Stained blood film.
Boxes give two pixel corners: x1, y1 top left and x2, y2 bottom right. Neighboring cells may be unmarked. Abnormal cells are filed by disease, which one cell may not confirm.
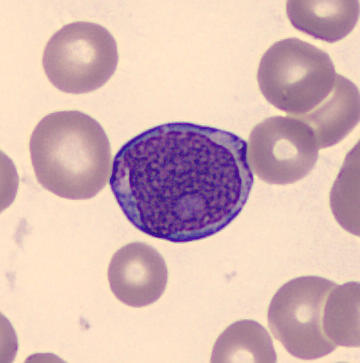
x1=108 y1=119 x2=255 y2=244: lymphoblast